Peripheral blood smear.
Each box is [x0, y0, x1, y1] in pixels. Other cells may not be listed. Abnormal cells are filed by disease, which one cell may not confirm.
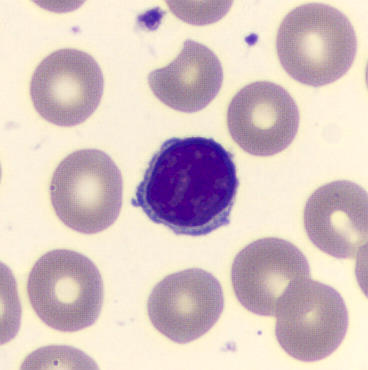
[132, 133, 241, 239]: chronic lymphocytic leukemia cell